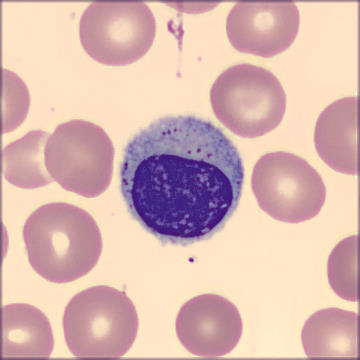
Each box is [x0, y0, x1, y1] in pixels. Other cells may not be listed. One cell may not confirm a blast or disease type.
Stained blood film.
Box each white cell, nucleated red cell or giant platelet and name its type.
Large granular lymphocyte: [118, 113, 245, 247]